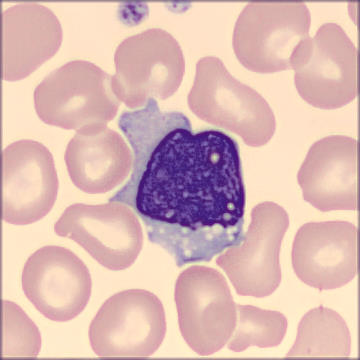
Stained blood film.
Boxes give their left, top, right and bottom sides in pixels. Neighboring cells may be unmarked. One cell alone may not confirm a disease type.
Large granular lymphocyte: left=121, top=103, right=248, bottom=268